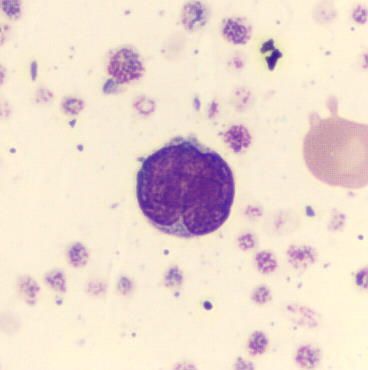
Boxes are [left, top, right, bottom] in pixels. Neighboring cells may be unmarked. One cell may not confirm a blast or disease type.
Blood smear, cell morphology.
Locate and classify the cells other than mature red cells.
Sézary cell: [134, 135, 236, 240]